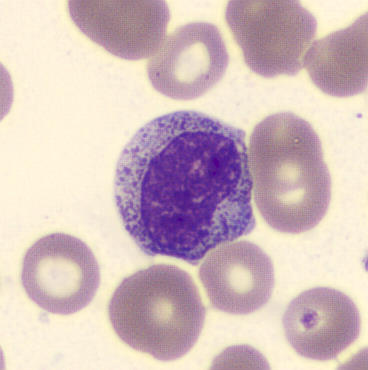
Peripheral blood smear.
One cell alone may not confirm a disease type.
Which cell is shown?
This is a myelocyte.